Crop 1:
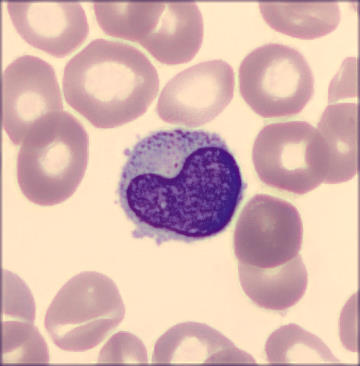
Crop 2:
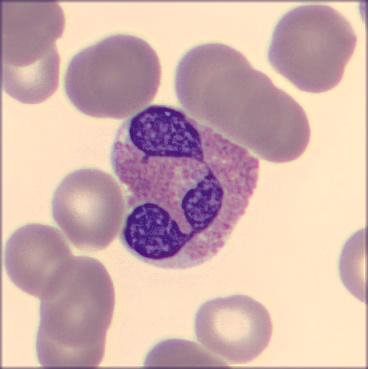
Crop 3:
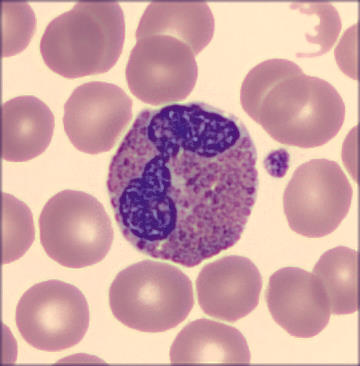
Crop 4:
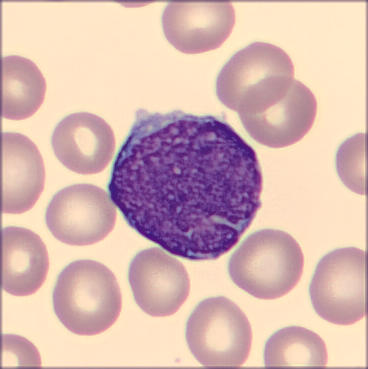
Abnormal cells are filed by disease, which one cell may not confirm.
Cells from blood smears; they may come from different patients.
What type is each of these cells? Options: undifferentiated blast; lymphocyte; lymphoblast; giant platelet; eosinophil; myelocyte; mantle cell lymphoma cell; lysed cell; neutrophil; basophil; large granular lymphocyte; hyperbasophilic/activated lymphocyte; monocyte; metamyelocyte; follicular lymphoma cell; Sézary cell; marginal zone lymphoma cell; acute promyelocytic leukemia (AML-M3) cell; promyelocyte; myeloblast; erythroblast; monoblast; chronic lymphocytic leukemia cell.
Crop 1: large granular lymphocyte
Crop 2: eosinophil
Crop 3: eosinophil
Crop 4: lymphoblast